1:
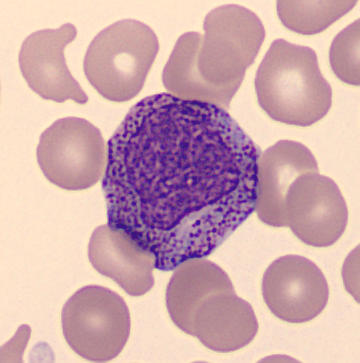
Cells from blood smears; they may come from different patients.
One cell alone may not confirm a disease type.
Promyelocyte.
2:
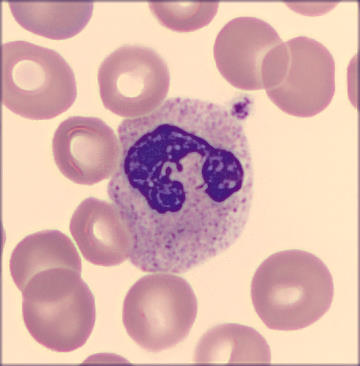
Neutrophil.
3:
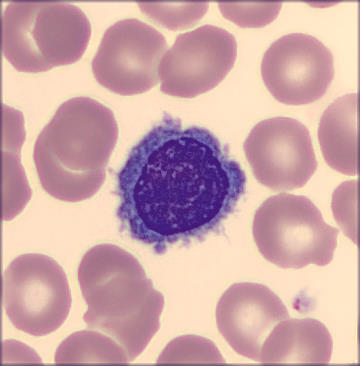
Hyperbasophilic/activated lymphocyte.